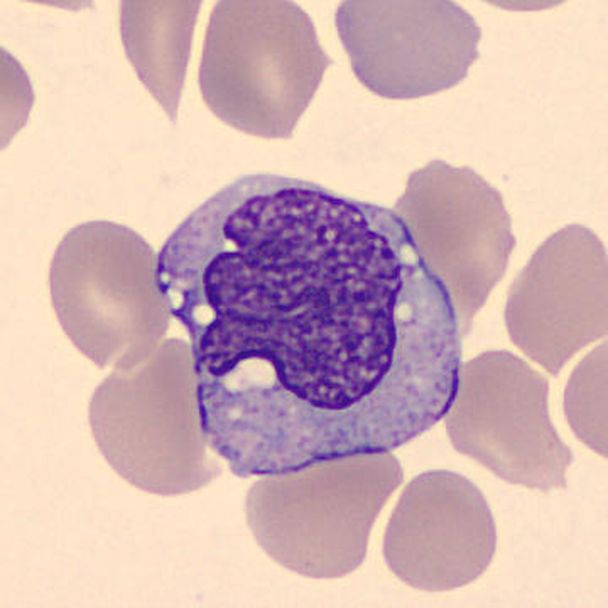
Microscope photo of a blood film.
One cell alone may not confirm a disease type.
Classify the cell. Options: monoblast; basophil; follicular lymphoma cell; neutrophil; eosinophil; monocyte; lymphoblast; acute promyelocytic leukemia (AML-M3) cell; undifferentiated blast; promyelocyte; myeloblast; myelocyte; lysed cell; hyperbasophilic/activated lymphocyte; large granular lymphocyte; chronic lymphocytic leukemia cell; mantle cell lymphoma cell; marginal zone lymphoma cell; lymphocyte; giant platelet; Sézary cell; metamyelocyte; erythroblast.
Monocyte.